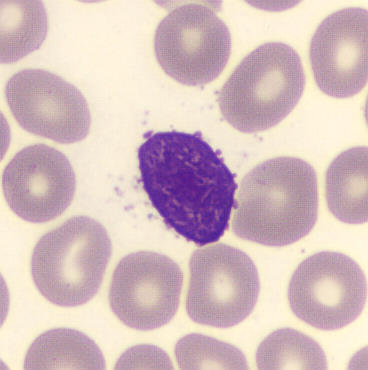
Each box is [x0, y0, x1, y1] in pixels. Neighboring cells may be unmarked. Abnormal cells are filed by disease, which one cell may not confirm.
Peripheral blood smear.
Lysed cell: [135, 127, 239, 246]